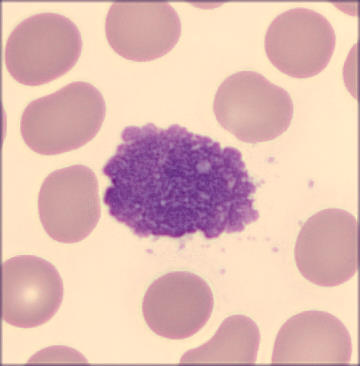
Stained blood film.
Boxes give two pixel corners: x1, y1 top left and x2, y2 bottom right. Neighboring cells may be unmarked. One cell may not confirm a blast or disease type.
Lysed cell: x1=100 y1=121 x2=257 y2=241